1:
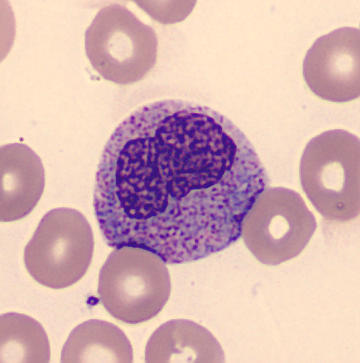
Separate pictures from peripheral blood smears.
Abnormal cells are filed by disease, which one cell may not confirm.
Metamyelocyte.
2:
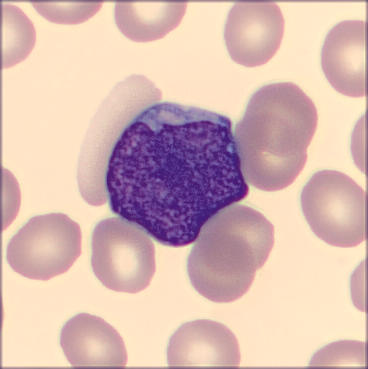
Lymphoblast.